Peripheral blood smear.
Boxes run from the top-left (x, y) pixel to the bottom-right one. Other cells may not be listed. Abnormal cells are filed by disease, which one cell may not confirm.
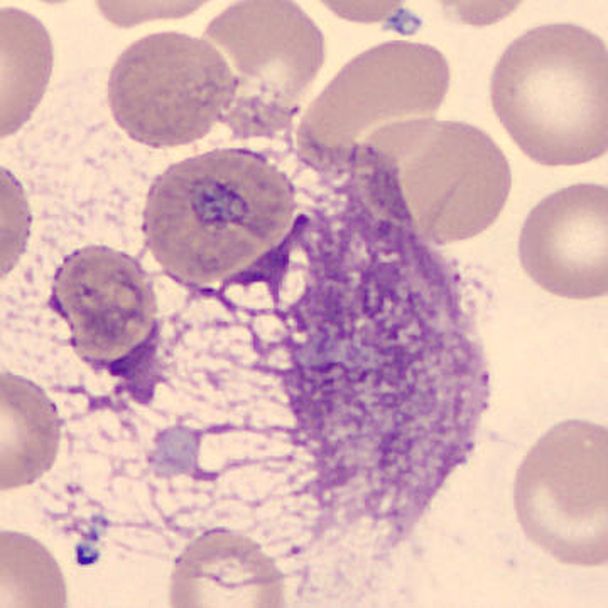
Lysed cell: (32, 95) to (487, 588)